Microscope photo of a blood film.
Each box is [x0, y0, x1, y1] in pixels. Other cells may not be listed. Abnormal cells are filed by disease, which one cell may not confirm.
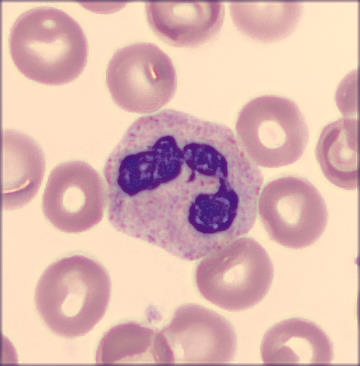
Neutrophil: [102, 108, 261, 261]